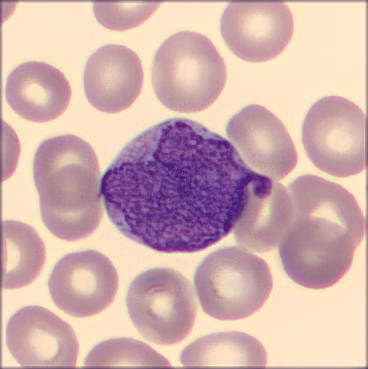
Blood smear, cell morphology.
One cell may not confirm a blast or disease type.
Classified as an acute promyelocytic leukemia (AML-M3) cell.